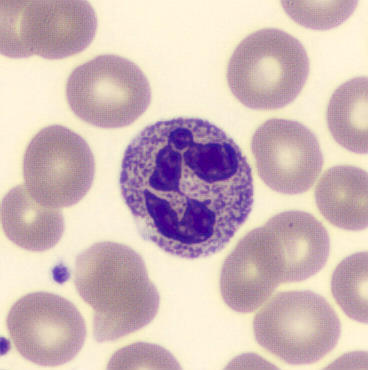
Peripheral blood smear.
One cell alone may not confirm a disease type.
Cell type: neutrophil.